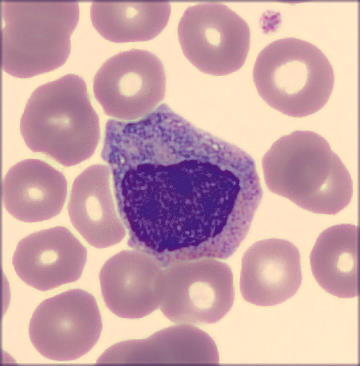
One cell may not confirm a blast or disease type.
Stained blood film.
The cell is a myelocyte.